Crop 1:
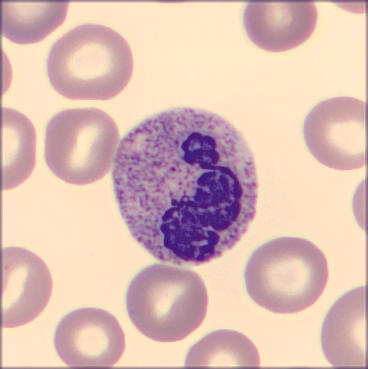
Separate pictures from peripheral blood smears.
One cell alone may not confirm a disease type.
Neutrophil.
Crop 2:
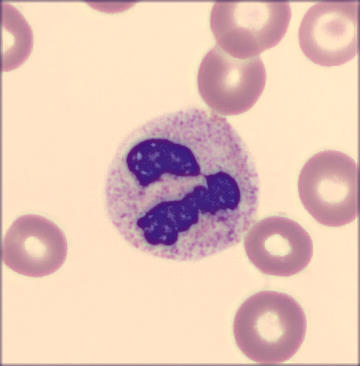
Neutrophil.